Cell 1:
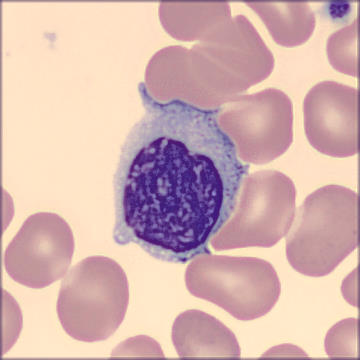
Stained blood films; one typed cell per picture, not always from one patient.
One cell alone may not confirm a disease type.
Large granular lymphocyte.
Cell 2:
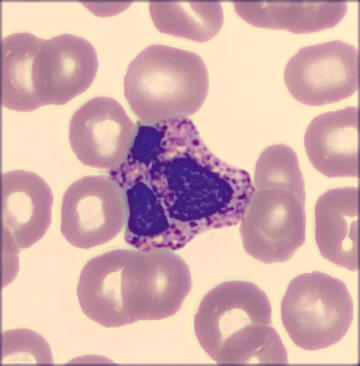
Basophil.